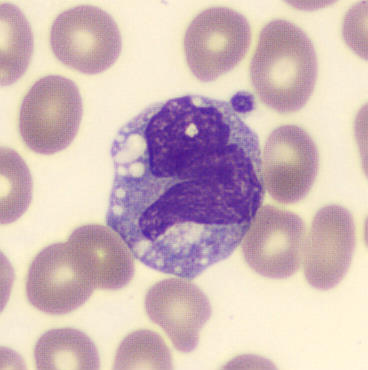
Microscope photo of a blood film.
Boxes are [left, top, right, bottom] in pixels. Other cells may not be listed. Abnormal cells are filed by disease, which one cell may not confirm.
Monocyte: [103, 90, 267, 281]